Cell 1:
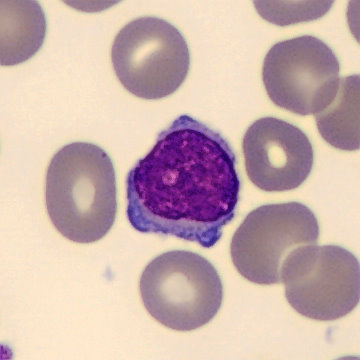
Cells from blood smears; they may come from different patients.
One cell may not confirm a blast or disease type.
Lymphocyte.
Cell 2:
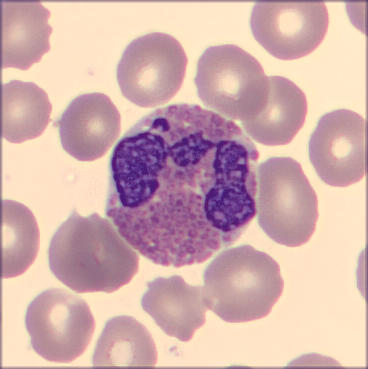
Eosinophil.
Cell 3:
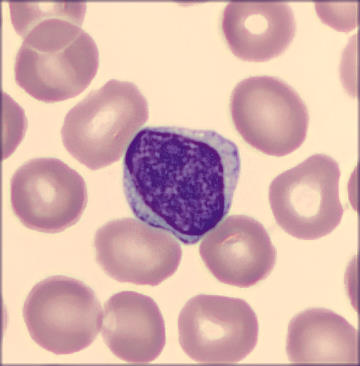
Chronic lymphocytic leukemia cell.
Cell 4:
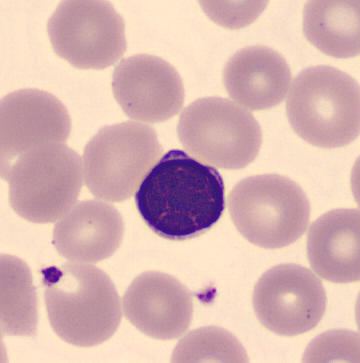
Chronic lymphocytic leukemia cell.